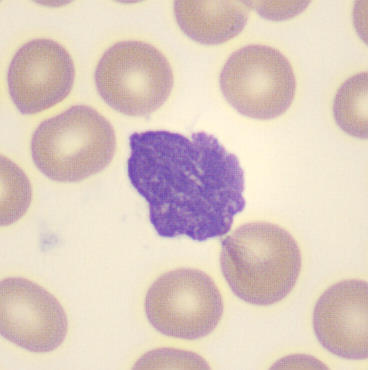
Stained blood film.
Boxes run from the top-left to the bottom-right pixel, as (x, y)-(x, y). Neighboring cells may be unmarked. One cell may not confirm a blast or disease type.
(125, 125)-(247, 242): lysed cell